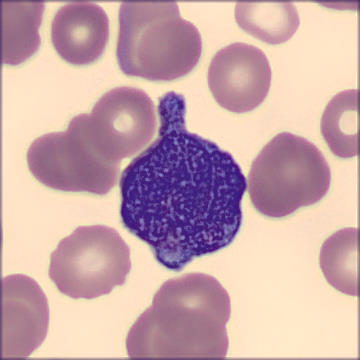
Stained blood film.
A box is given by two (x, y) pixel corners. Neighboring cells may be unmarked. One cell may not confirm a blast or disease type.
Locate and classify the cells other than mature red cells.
Acute promyelocytic leukemia (AML-M3) cell: (119, 131)-(247, 270)